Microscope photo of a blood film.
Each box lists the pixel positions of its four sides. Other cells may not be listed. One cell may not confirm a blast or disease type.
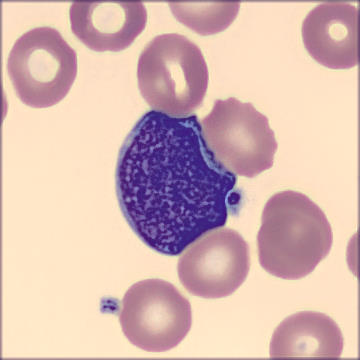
left=111, top=102, right=238, bottom=256: undifferentiated blast